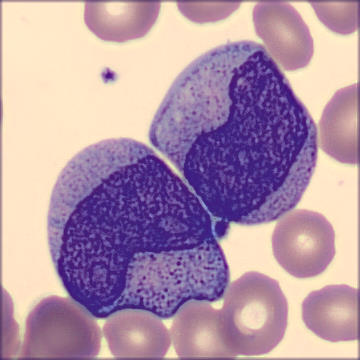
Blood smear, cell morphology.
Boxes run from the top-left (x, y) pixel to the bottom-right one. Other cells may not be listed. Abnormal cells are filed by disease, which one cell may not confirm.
(45, 134) to (227, 323): acute promyelocytic leukemia (AML-M3) cell
(147, 41) to (320, 227): acute promyelocytic leukemia (AML-M3) cell